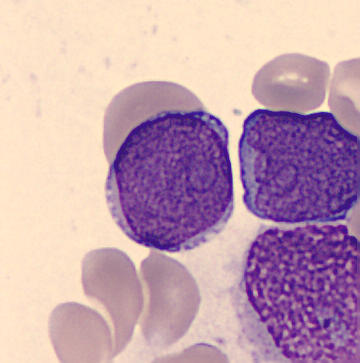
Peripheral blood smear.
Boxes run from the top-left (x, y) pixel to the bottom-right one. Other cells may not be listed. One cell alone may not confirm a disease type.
Myeloblast: (101, 81) to (236, 254)
Myeloblast: (233, 92) to (347, 210)